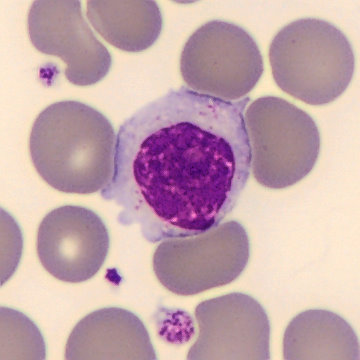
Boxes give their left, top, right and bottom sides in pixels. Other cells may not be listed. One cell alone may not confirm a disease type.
Microscope photo of a blood film.
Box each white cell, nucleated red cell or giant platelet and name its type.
Hyperbasophilic/activated lymphocyte: left=109, top=87, right=255, bottom=243